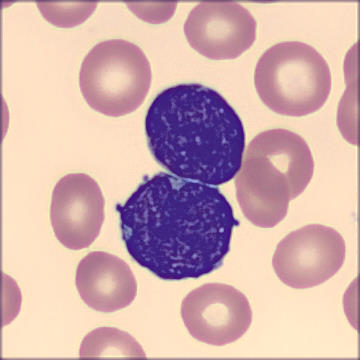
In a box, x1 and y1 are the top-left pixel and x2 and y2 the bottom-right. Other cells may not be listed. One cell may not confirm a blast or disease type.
Blood smear, cell morphology.
x1=116 y1=168 x2=237 y2=282: undifferentiated blast
x1=144 y1=80 x2=244 y2=186: undifferentiated blast